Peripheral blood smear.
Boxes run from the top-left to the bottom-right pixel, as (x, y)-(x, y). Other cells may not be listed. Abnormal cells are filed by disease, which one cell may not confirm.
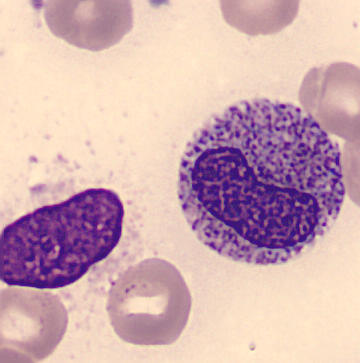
(174, 96)-(347, 267): metamyelocyte